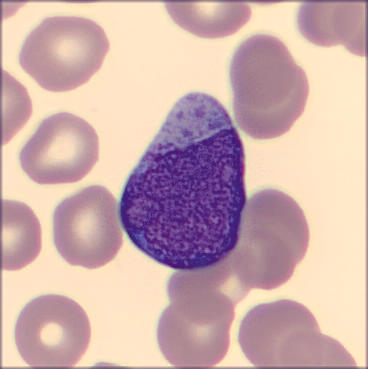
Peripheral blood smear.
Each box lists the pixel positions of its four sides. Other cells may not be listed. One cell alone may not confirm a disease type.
Myeloblast: left=116, top=90, right=248, bottom=272